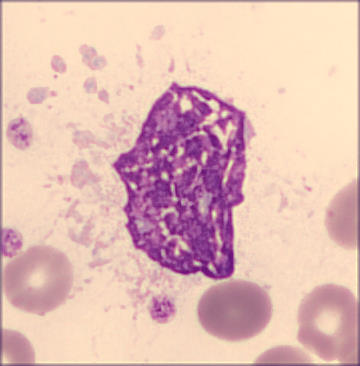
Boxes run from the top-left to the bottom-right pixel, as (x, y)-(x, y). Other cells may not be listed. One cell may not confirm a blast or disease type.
Peripheral blood smear.
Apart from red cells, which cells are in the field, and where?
Lysed cell: (112, 82)-(253, 283)